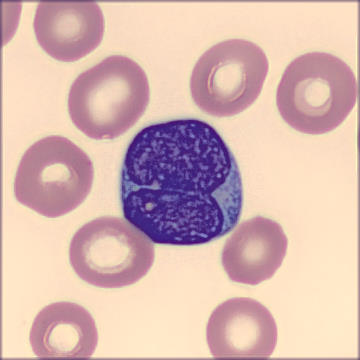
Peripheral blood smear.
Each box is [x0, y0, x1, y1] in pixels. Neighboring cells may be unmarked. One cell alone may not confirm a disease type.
Undifferentiated blast: [116, 116, 246, 247]